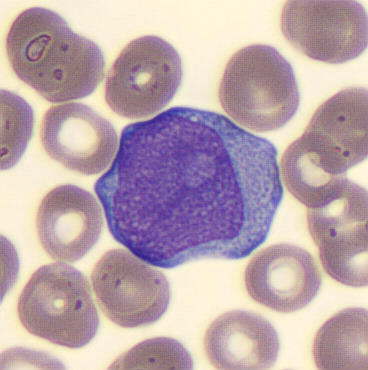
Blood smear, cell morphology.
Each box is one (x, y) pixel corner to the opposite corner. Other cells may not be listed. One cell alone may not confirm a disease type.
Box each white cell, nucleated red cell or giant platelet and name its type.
Myeloblast: (60, 77) to (309, 292)